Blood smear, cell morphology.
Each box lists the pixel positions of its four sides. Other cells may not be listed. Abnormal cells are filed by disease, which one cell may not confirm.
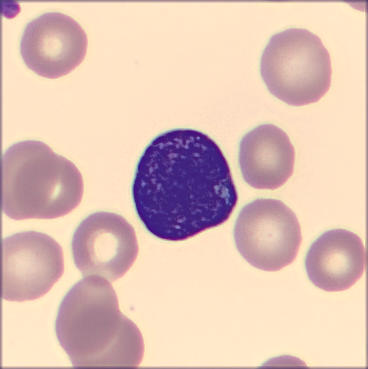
Lymphoblast: left=130, top=125, right=237, bottom=242